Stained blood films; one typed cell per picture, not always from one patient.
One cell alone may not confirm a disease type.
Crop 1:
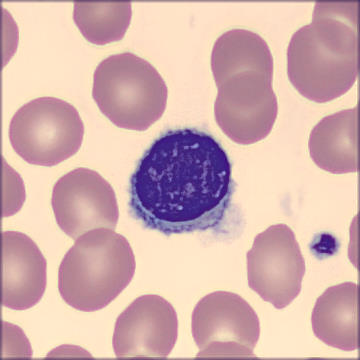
Chronic lymphocytic leukemia cell.
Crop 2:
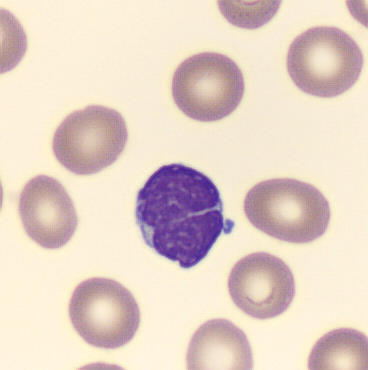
Follicular lymphoma cell.